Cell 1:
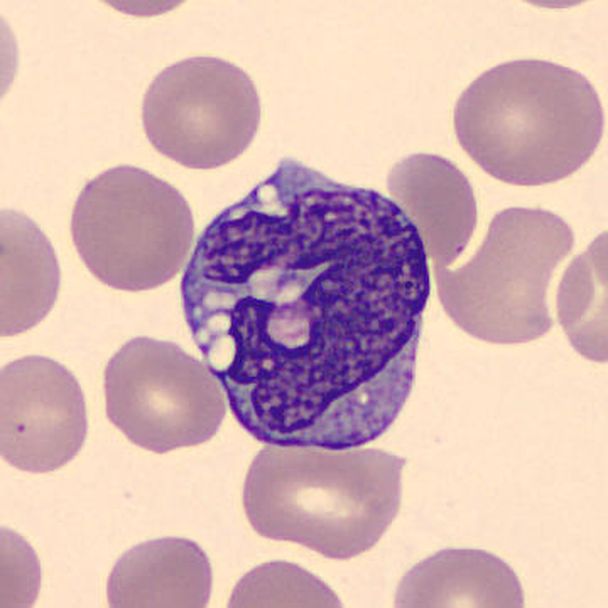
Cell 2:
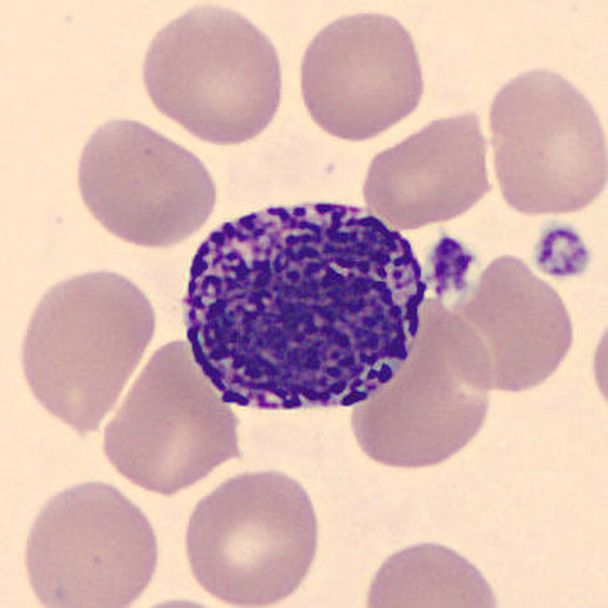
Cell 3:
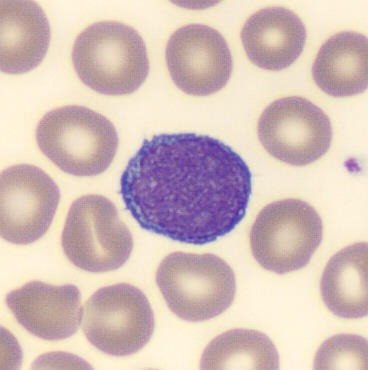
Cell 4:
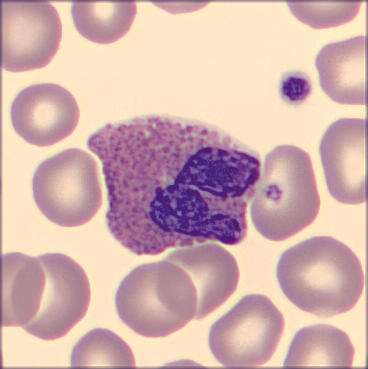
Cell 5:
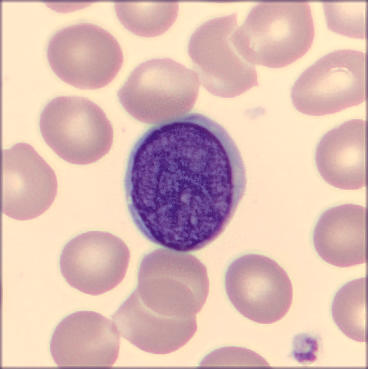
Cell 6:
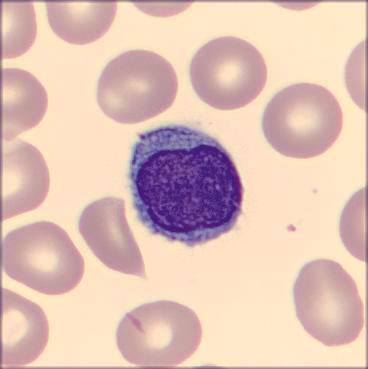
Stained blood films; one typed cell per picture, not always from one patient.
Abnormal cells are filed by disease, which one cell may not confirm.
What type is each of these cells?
Cell 1: monocyte
Cell 2: basophil
Cell 3: hyperbasophilic/activated lymphocyte
Cell 4: eosinophil
Cell 5: Sézary cell
Cell 6: chronic lymphocytic leukemia cell